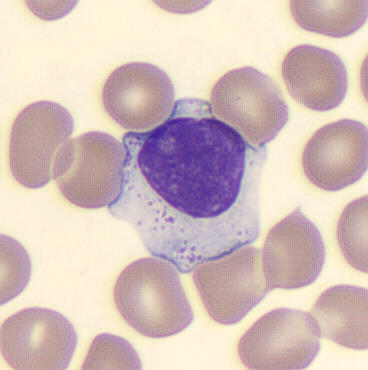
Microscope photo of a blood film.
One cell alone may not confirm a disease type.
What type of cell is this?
Large granular lymphocyte.